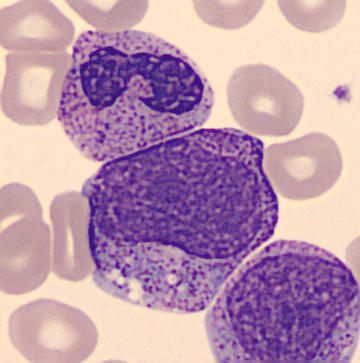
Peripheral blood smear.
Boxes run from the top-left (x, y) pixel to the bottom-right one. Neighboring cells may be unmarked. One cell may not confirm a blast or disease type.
Promyelocyte: (84, 126) to (277, 315)